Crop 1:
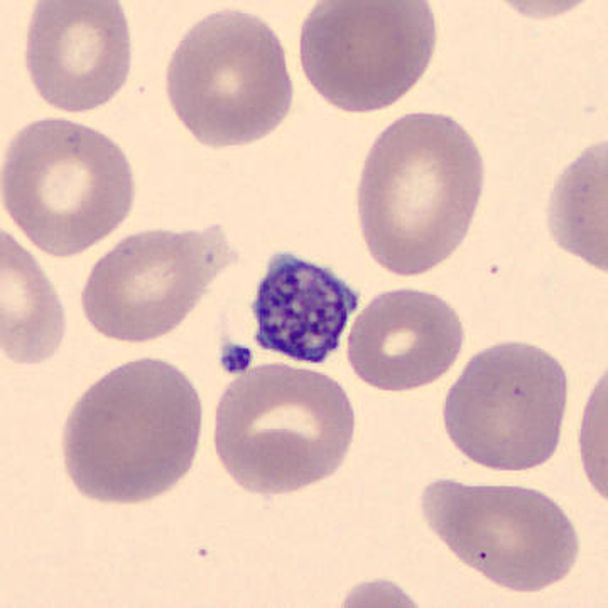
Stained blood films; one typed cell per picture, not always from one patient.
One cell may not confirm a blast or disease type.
Giant platelet.
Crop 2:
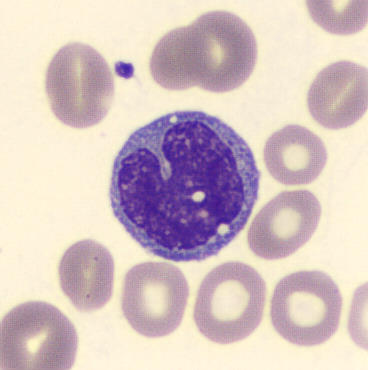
Monocyte.
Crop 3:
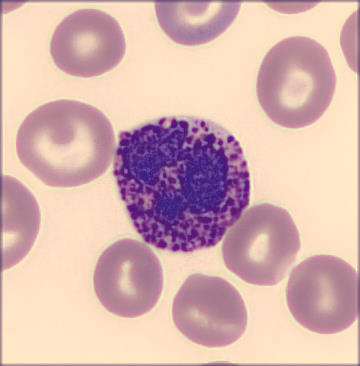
Basophil.